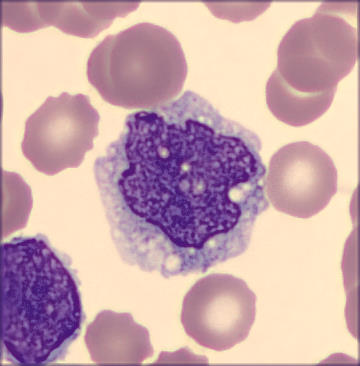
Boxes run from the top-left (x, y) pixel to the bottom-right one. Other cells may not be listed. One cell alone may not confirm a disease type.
Peripheral blood smear.
Monocyte: (90, 88) to (270, 280)